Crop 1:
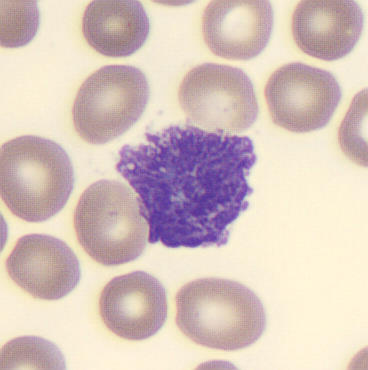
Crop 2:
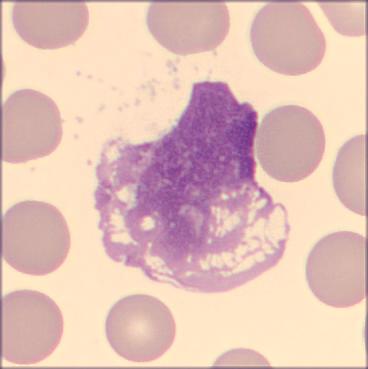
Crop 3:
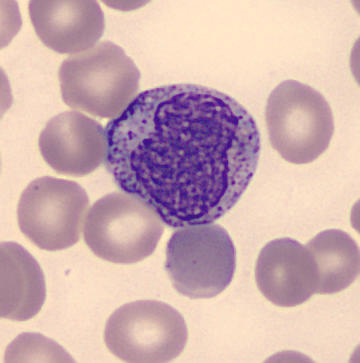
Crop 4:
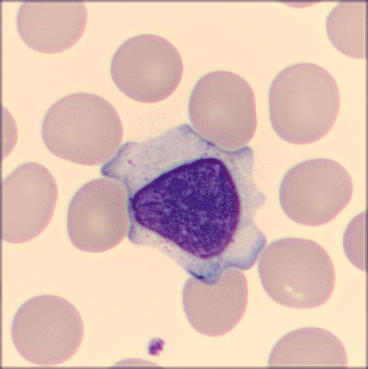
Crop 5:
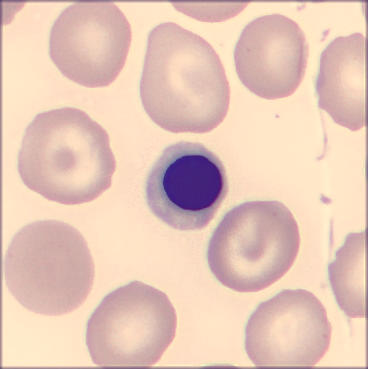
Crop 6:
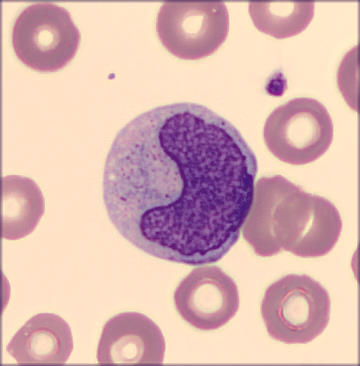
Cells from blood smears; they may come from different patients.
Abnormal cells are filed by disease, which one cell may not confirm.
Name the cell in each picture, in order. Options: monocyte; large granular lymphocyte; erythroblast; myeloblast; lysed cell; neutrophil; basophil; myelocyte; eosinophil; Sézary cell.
Crop 1: lysed cell
Crop 2: lysed cell
Crop 3: myelocyte
Crop 4: large granular lymphocyte
Crop 5: erythroblast
Crop 6: monocyte